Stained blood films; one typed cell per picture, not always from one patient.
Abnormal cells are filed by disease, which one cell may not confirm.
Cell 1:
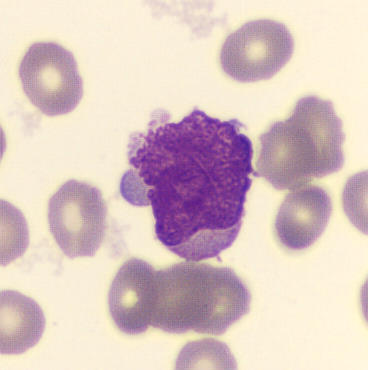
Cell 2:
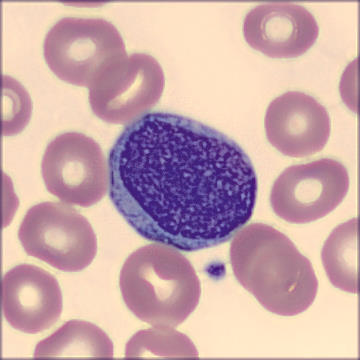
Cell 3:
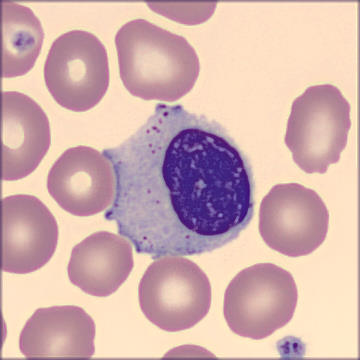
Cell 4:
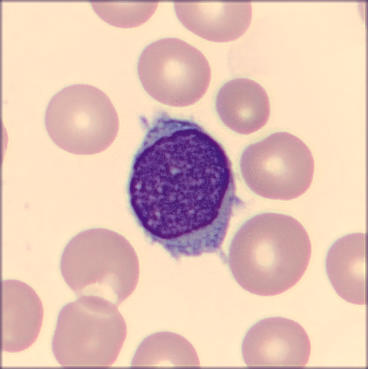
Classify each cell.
Cell 1: acute promyelocytic leukemia (AML-M3) cell
Cell 2: myeloblast
Cell 3: large granular lymphocyte
Cell 4: marginal zone lymphoma cell